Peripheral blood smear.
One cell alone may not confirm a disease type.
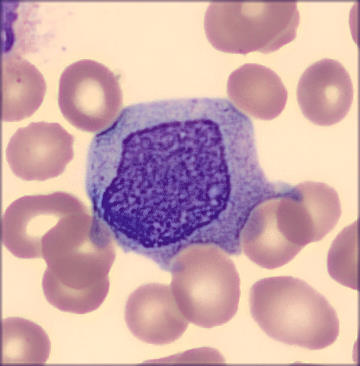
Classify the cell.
Myelocyte.